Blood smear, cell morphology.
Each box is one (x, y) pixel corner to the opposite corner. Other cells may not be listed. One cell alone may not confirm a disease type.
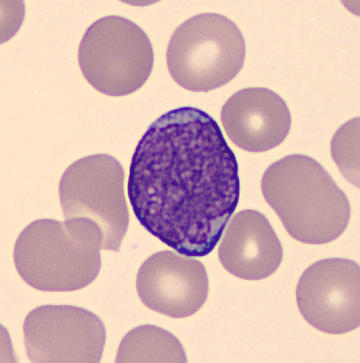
Lymphoblast: (124, 105) to (241, 256)